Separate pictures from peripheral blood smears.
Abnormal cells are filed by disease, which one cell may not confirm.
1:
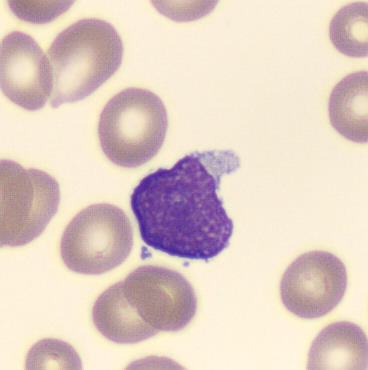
Lymphoblast.
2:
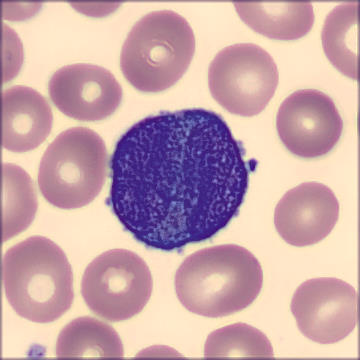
Acute promyelocytic leukemia (AML-M3) cell.
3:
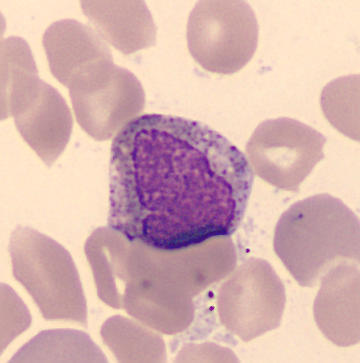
Myelocyte.
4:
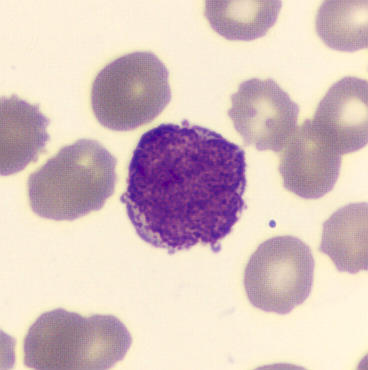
Acute promyelocytic leukemia (AML-M3) cell.